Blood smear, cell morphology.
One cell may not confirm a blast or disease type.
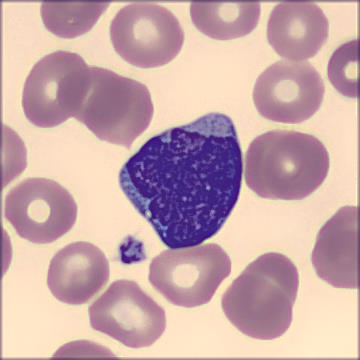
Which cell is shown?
Undifferentiated blast.